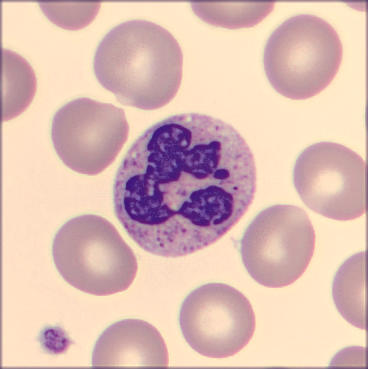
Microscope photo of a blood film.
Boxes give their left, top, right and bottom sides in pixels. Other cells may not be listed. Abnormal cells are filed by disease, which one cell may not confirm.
left=112, top=111, right=257, bottom=260: neutrophil